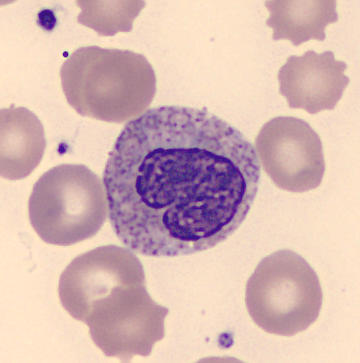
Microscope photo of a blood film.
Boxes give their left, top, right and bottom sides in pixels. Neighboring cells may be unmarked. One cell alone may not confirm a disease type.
Metamyelocyte: left=101, top=101, right=261, bottom=257